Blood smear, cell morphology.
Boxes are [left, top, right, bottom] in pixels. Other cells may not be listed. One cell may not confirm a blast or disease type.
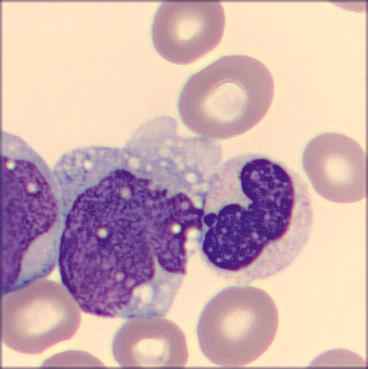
Monoblast: [47, 124, 215, 323]
Neutrophil: [195, 143, 302, 271]